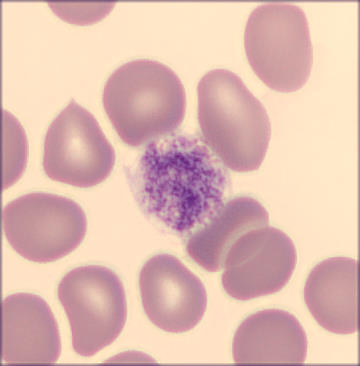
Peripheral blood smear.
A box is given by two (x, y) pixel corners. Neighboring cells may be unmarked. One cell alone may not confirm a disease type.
(125, 131)-(226, 234): giant platelet